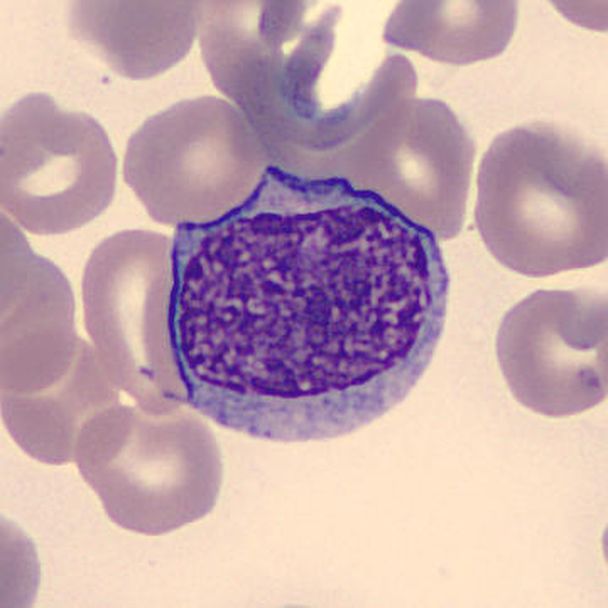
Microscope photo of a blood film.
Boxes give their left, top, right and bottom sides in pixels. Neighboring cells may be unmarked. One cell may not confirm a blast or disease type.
Monoblast: left=165, top=162, right=456, bottom=446